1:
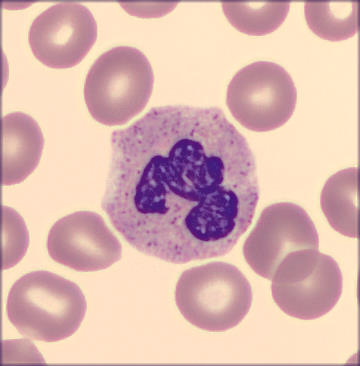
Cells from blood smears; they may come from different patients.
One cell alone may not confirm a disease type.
Neutrophil.
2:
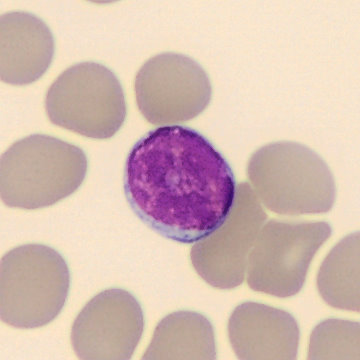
Chronic lymphocytic leukemia cell.
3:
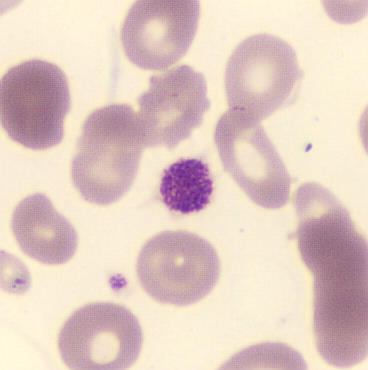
Giant platelet.
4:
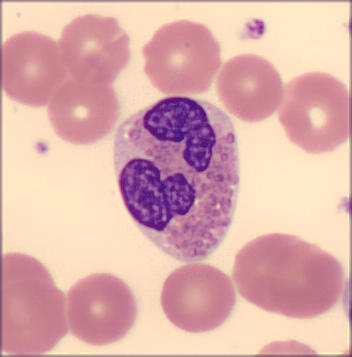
Eosinophil.
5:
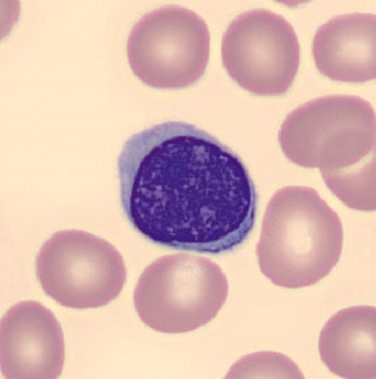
Lymphocyte.
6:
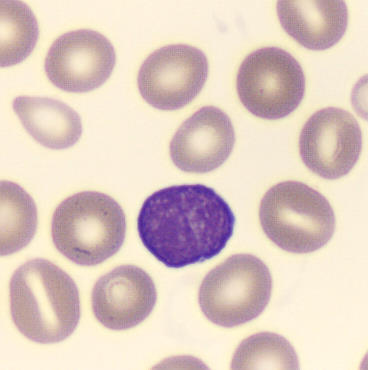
Follicular lymphoma cell.
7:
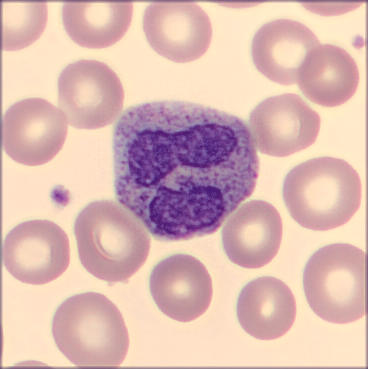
Neutrophil.
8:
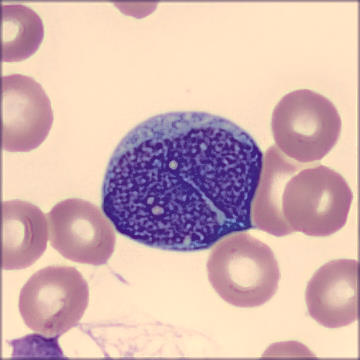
Undifferentiated blast.